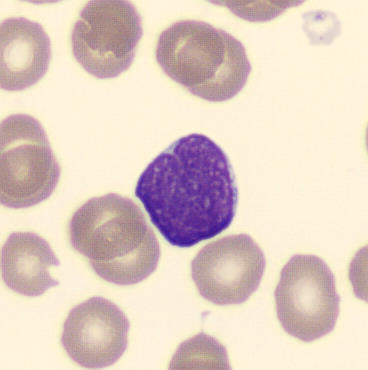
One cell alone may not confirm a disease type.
Blood smear, cell morphology.
Classified as a lymphoblast.